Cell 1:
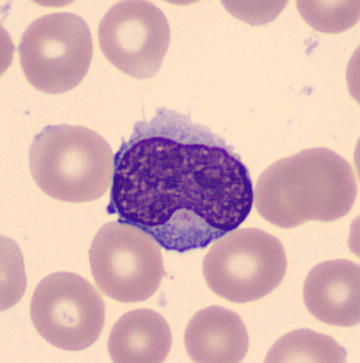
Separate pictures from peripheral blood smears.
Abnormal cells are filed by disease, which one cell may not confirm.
Hyperbasophilic/activated lymphocyte.
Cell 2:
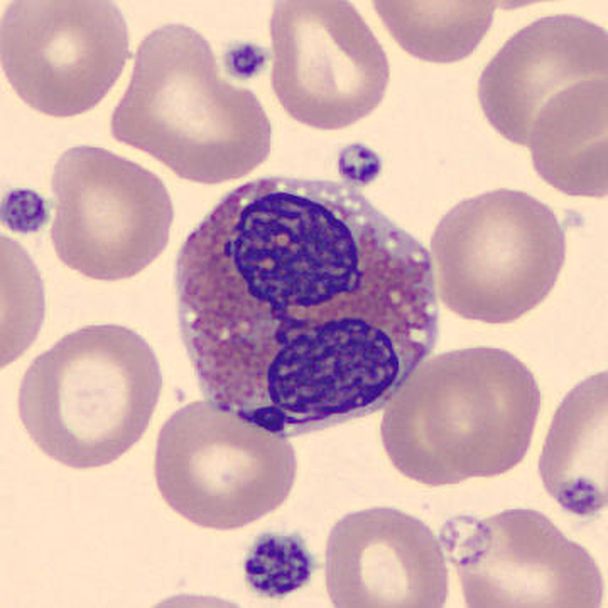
Eosinophil.
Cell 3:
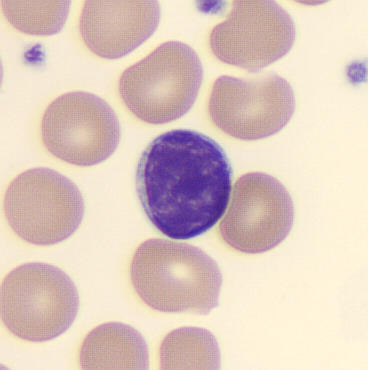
Chronic lymphocytic leukemia cell.
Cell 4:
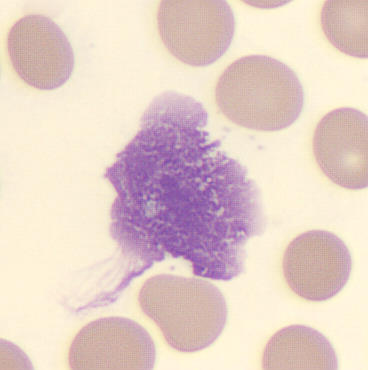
Lysed cell.
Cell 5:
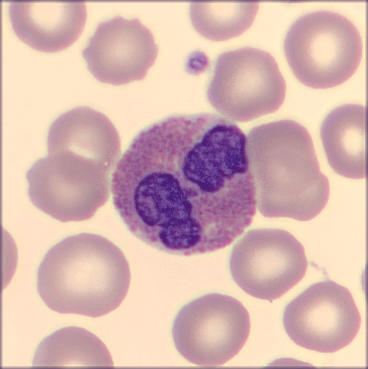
Eosinophil.
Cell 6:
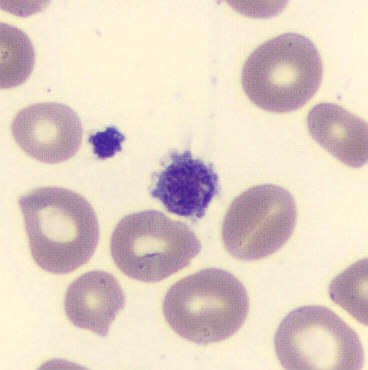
Giant platelet.
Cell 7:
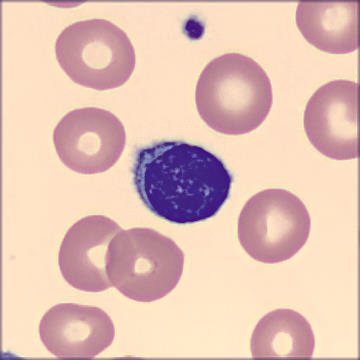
Chronic lymphocytic leukemia cell.
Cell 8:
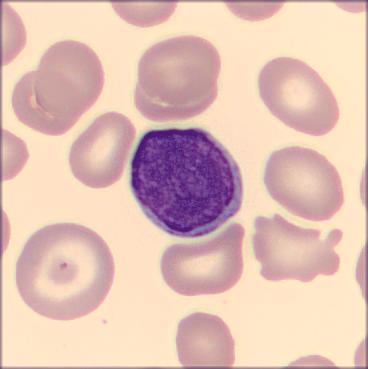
Lymphocyte.